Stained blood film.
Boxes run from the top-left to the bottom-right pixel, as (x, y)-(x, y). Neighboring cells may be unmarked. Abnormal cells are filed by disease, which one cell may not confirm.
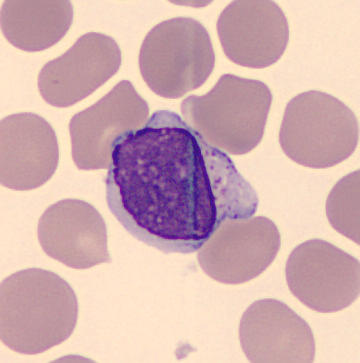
Large granular lymphocyte: (101, 108)-(250, 256)